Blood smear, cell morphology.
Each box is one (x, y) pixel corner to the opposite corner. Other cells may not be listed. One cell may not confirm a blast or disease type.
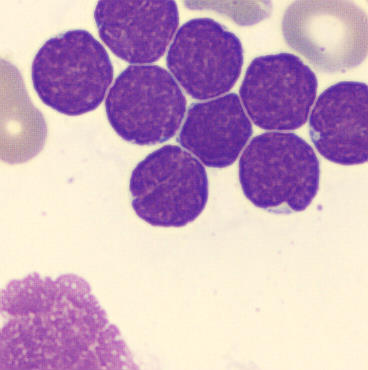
(0, 268) to (149, 370): lysed cell
(20, 6) to (117, 117): follicular lymphoma cell
(110, 63) to (171, 142): follicular lymphoma cell
(119, 132) to (209, 224): follicular lymphoma cell
(161, 4) to (236, 96): follicular lymphoma cell
(233, 45) to (325, 125): follicular lymphoma cell
(236, 130) to (322, 216): follicular lymphoma cell
(296, 70) to (361, 164): follicular lymphoma cell
8 cells are marked: follicular lymphoma cell (7) and lysed cell (1).